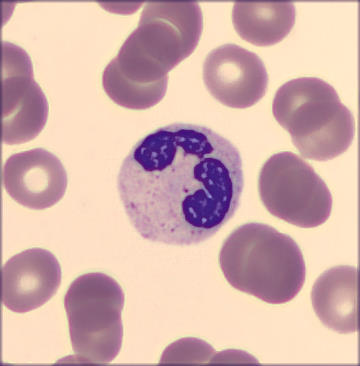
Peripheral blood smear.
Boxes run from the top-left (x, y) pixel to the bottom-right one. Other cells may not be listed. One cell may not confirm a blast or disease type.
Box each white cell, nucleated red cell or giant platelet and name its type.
Neutrophil: (116, 121) to (245, 247)